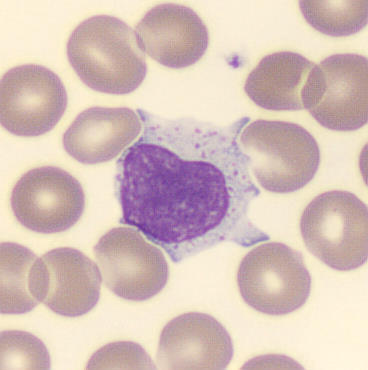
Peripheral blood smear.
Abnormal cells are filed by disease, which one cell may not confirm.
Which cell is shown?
This is a large granular lymphocyte.